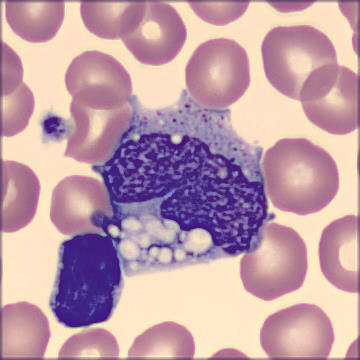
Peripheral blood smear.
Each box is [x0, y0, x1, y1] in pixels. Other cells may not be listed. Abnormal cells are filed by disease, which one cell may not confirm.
Lymphocyte: [32, 210, 129, 328]
Monocyte: [93, 93, 269, 271]